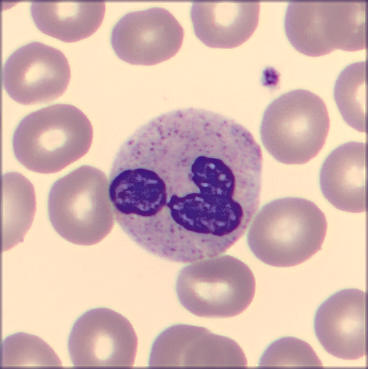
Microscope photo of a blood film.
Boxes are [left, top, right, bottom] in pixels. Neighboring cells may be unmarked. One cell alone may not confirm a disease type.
Neutrophil: [107, 107, 263, 265]